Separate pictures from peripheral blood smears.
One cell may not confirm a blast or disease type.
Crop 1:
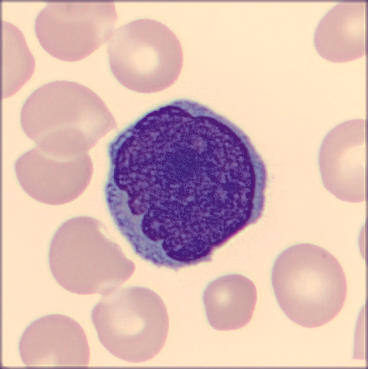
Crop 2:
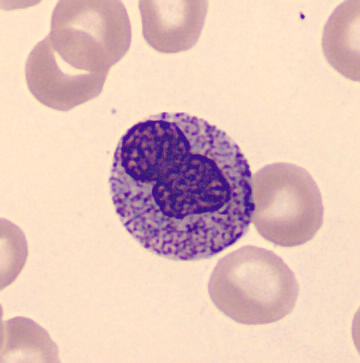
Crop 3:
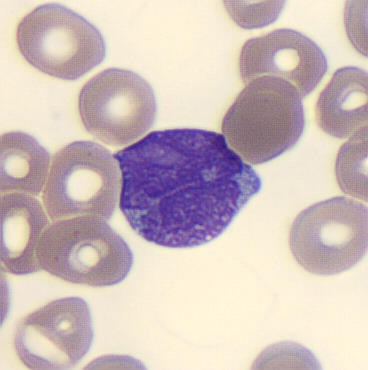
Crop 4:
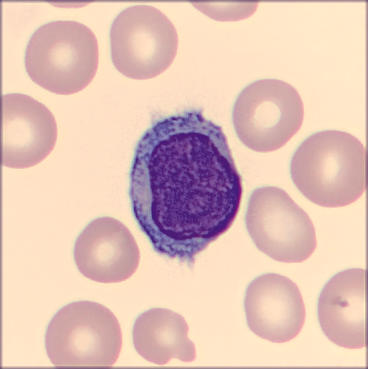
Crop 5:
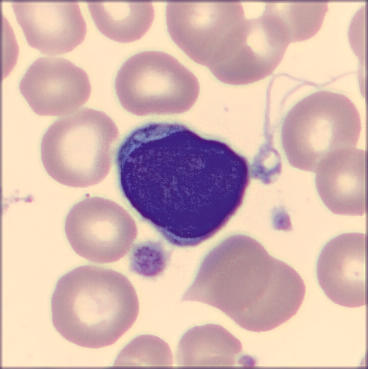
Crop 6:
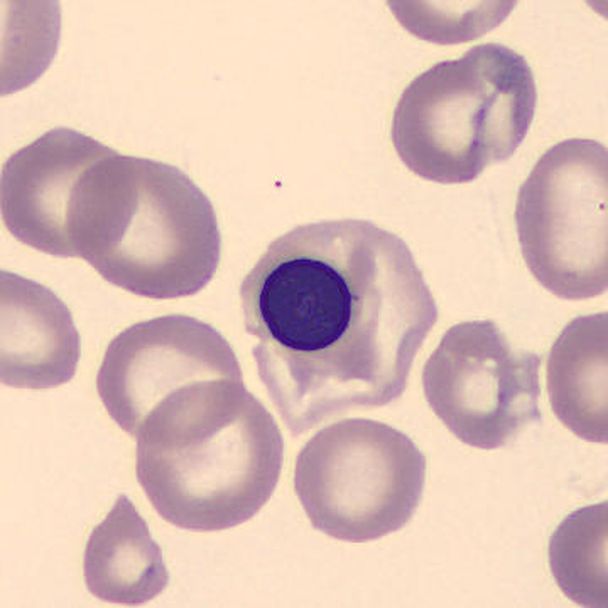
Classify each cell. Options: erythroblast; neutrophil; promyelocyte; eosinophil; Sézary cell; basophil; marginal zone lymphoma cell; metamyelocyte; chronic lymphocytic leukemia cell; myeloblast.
Crop 1: Sézary cell
Crop 2: metamyelocyte
Crop 3: myeloblast
Crop 4: marginal zone lymphoma cell
Crop 5: Sézary cell
Crop 6: erythroblast